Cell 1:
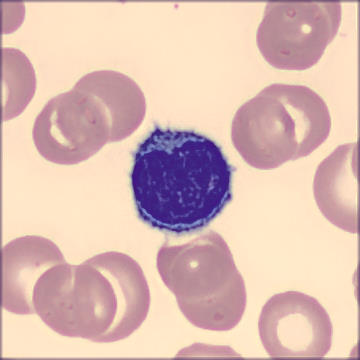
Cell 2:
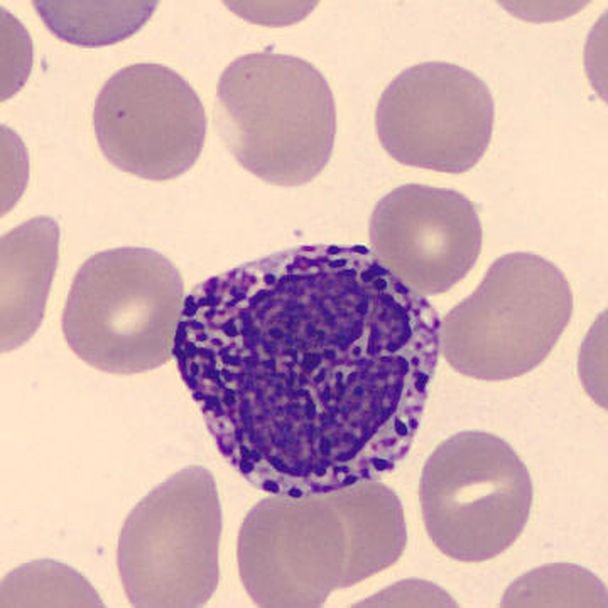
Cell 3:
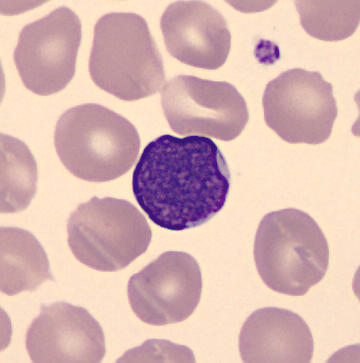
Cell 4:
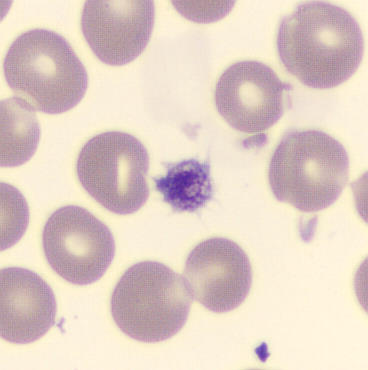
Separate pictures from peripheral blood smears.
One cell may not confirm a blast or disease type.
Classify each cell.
Cell 1: large granular lymphocyte
Cell 2: basophil
Cell 3: follicular lymphoma cell
Cell 4: giant platelet